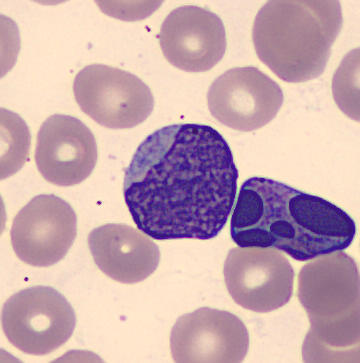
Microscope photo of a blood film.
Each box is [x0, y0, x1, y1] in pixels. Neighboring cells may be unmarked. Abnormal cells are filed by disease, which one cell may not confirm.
Undifferentiated blast: [122, 122, 239, 241]